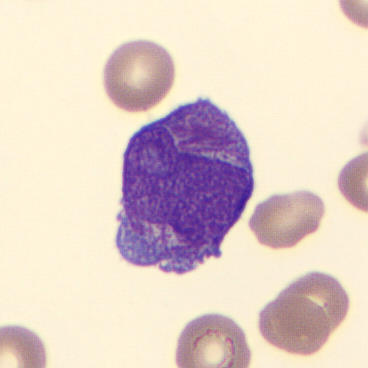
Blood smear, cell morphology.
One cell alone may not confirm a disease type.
Acute promyelocytic leukemia (AML-M3) cell.